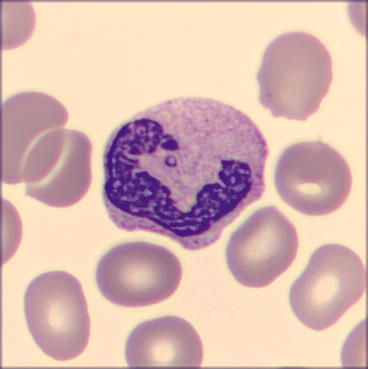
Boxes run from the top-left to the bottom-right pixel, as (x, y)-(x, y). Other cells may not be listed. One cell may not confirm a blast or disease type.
Microscope photo of a blood film.
Neutrophil: (98, 95)-(267, 251)